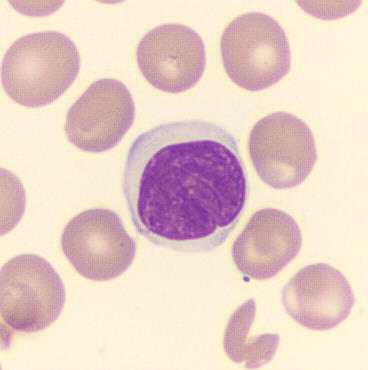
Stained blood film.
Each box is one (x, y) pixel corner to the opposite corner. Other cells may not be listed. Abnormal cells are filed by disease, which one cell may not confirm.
(123, 119) to (250, 255): Sézary cell